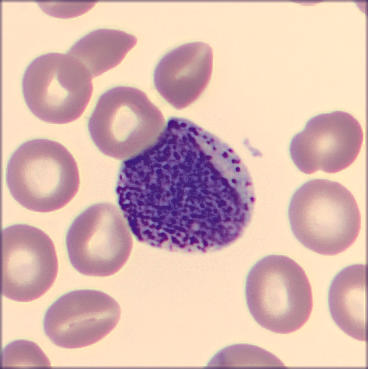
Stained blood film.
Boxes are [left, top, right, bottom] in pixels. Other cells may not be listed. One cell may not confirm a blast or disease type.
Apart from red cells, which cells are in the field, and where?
Myelocyte: [113, 118, 256, 258]